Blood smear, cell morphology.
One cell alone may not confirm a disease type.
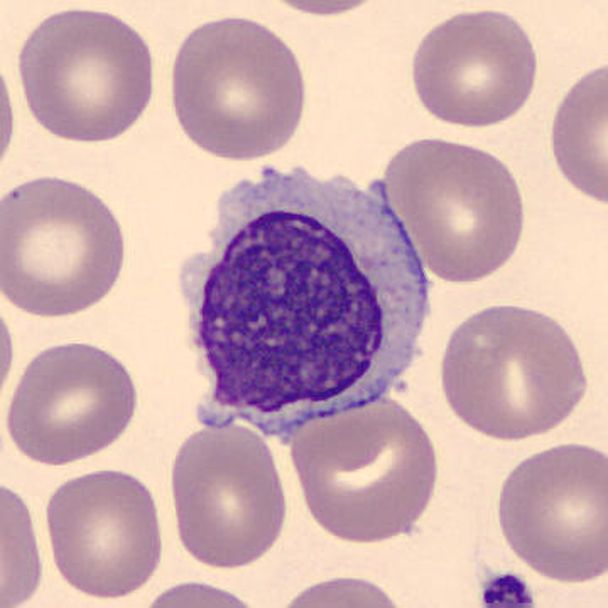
Marginal zone lymphoma cell.